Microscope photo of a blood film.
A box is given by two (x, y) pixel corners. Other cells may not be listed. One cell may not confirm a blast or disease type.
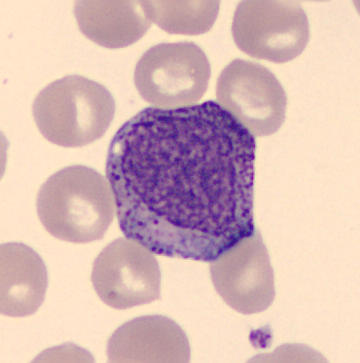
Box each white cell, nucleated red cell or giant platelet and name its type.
Myelocyte: (103, 101)-(257, 262)